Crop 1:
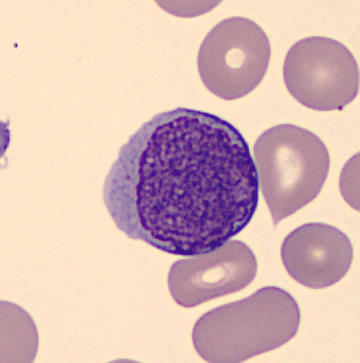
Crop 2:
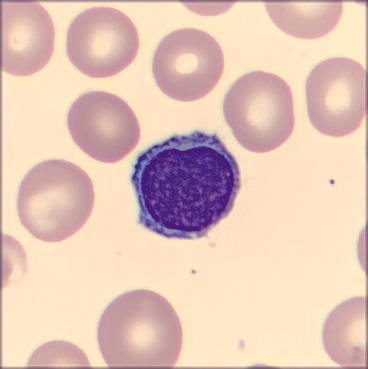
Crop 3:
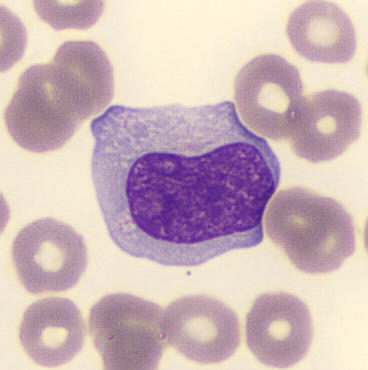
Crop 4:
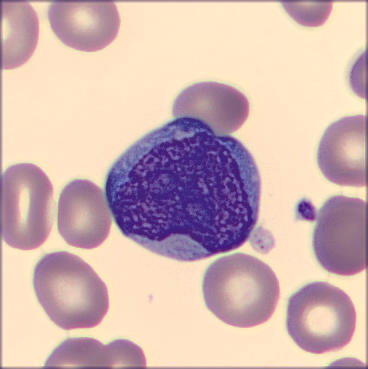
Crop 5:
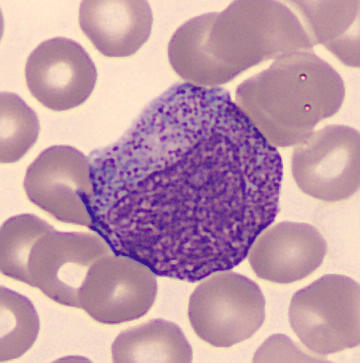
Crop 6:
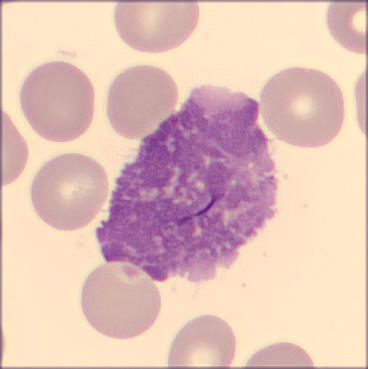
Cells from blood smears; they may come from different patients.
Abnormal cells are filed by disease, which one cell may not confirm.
Crop 1: myeloblast
Crop 2: chronic lymphocytic leukemia cell
Crop 3: hyperbasophilic/activated lymphocyte
Crop 4: lymphoblast
Crop 5: promyelocyte
Crop 6: lysed cell